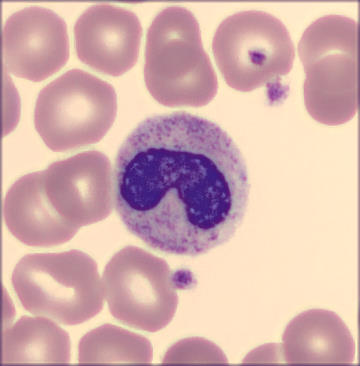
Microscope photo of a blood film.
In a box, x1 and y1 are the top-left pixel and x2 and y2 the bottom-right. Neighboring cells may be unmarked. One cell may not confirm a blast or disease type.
Neutrophil: x1=113 y1=111 x2=251 y2=258